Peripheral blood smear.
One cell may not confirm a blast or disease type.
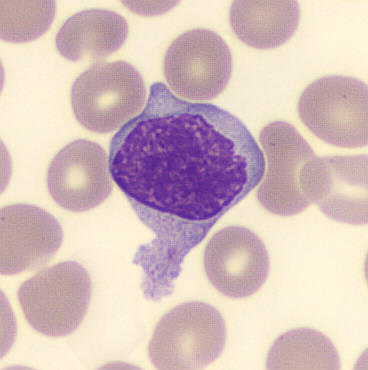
Hyperbasophilic/activated lymphocyte.